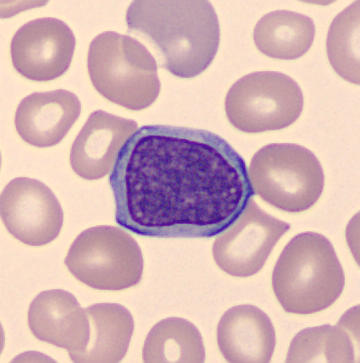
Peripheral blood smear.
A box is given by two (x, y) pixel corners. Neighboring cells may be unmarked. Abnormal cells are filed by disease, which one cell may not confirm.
Hyperbasophilic/activated lymphocyte: (109, 122)-(250, 239)